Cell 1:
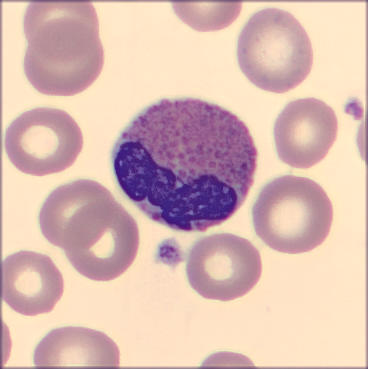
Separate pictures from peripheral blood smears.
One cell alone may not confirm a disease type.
Eosinophil.
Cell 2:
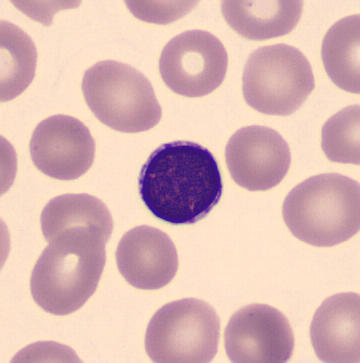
Chronic lymphocytic leukemia cell.
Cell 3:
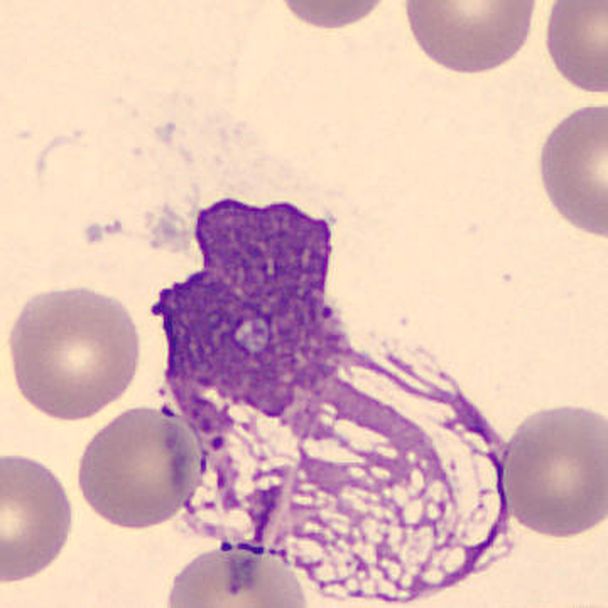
Lysed cell.
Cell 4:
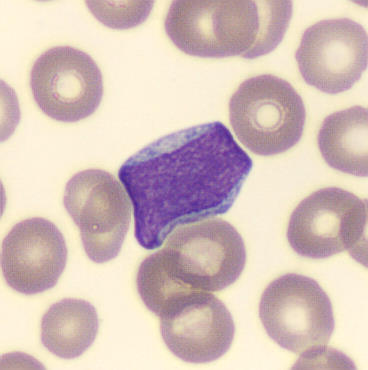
Undifferentiated blast.
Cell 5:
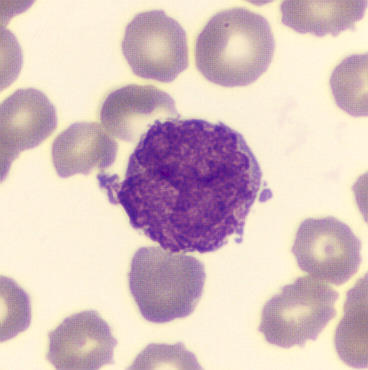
Acute promyelocytic leukemia (AML-M3) cell.
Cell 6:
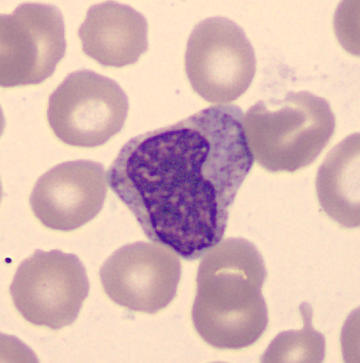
Metamyelocyte.